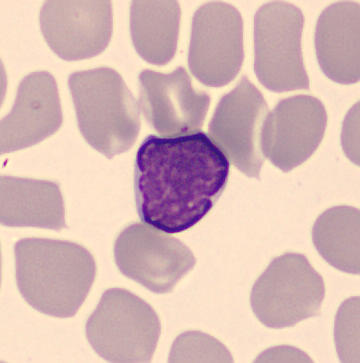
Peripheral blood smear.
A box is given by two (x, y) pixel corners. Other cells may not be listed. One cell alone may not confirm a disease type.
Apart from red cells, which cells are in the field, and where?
Follicular lymphoma cell: (130, 127)-(229, 234)